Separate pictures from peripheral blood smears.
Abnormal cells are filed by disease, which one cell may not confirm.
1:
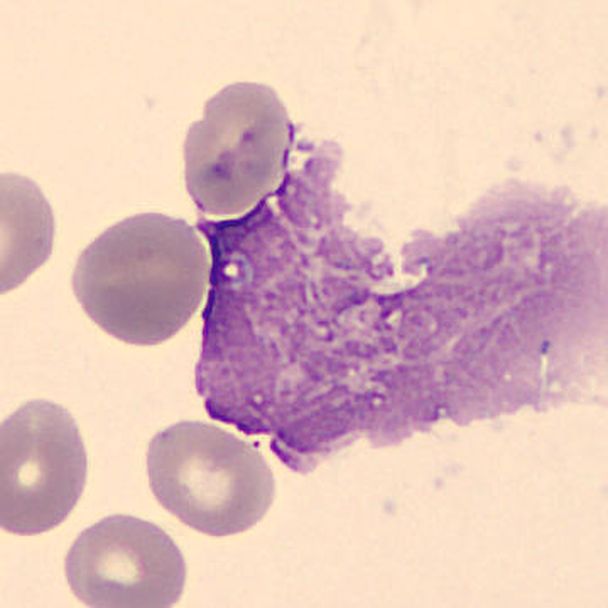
Lysed cell.
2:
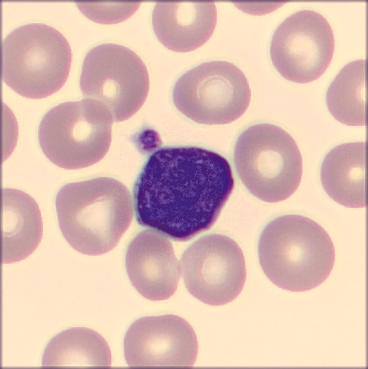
Chronic lymphocytic leukemia cell.
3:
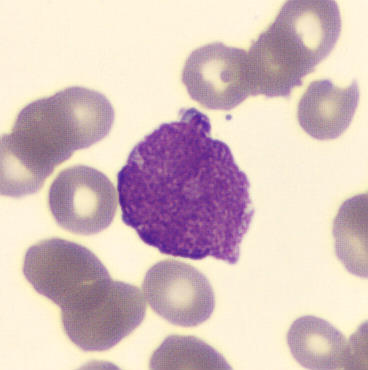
Acute promyelocytic leukemia (AML-M3) cell.
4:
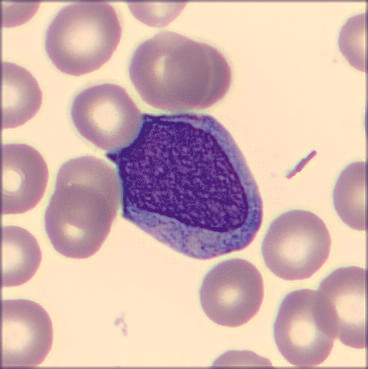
Myeloblast.
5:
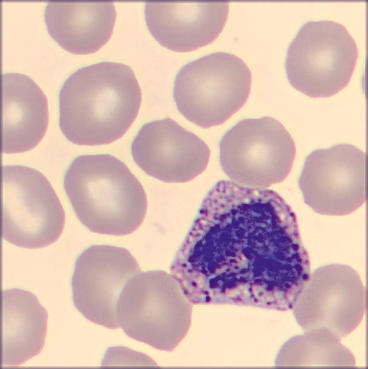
Basophil.
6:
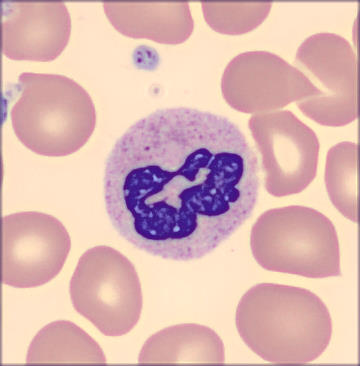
Neutrophil.